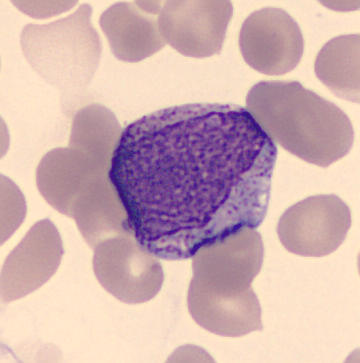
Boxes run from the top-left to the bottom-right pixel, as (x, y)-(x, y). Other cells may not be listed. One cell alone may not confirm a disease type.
Microscope photo of a blood film.
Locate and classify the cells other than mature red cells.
Promyelocyte: (108, 98)-(277, 261)